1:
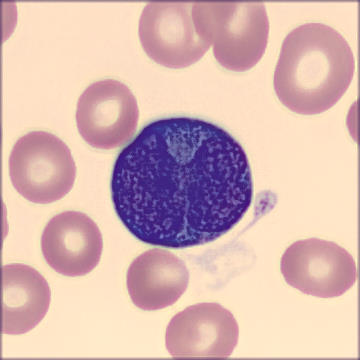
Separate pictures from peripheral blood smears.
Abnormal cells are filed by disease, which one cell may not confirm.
Acute promyelocytic leukemia (AML-M3) cell.
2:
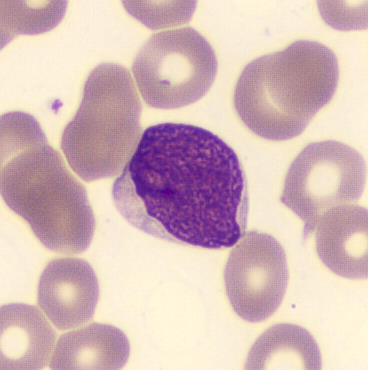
Myeloblast.
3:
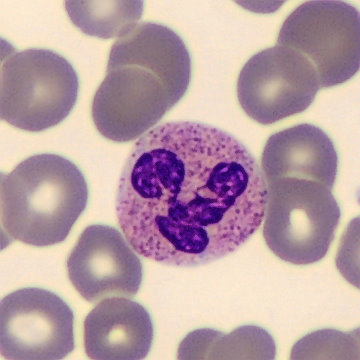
Neutrophil.
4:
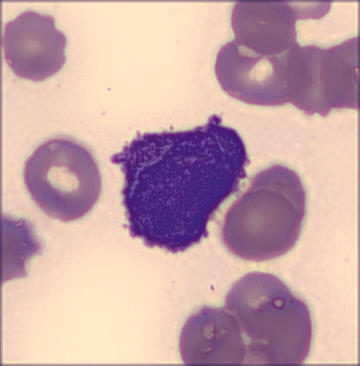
Acute promyelocytic leukemia (AML-M3) cell.